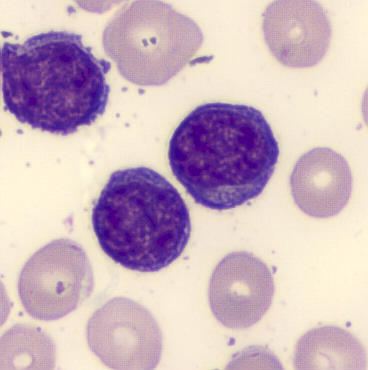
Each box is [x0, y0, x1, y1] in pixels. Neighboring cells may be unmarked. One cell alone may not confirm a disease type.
Stained blood film.
[1, 26, 112, 138]: lymphoblast
[90, 162, 193, 275]: lymphoblast
[167, 98, 280, 212]: lymphoblast
3 cells are marked: lymphoblast (3).